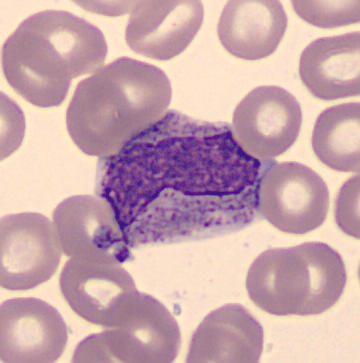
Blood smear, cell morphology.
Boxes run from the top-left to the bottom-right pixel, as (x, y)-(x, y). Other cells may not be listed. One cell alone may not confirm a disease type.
(93, 106)-(265, 246): metamyelocyte